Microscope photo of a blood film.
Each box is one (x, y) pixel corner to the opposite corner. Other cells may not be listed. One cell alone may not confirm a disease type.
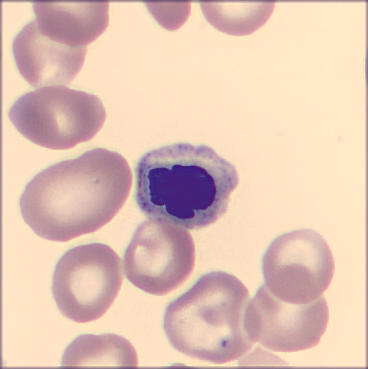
Erythroblast: (133, 139) to (237, 230)